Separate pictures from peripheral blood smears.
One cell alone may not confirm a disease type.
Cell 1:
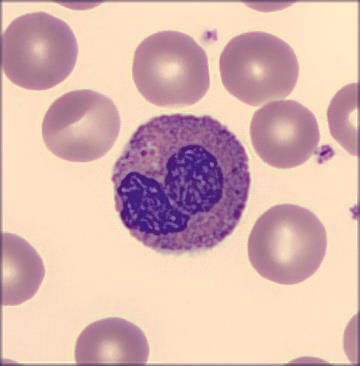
Eosinophil.
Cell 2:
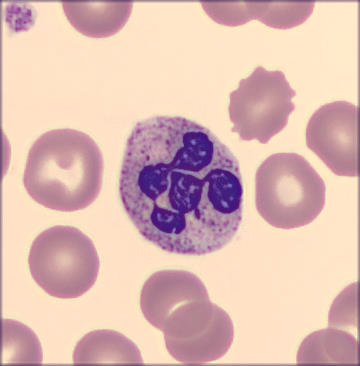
Neutrophil.
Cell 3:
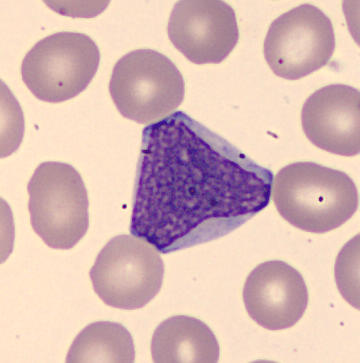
Mantle cell lymphoma cell.
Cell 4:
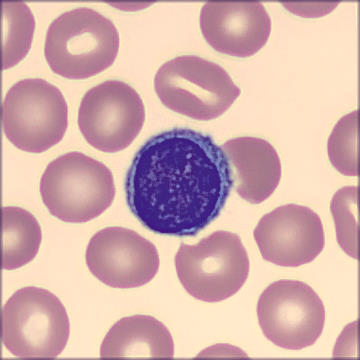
Chronic lymphocytic leukemia cell.